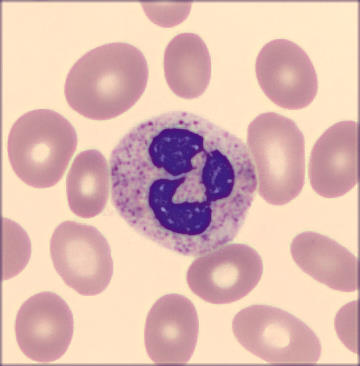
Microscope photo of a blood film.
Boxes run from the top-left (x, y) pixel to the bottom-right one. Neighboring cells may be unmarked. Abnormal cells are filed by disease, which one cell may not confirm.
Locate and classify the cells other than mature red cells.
Neutrophil: (108, 108) to (257, 258)